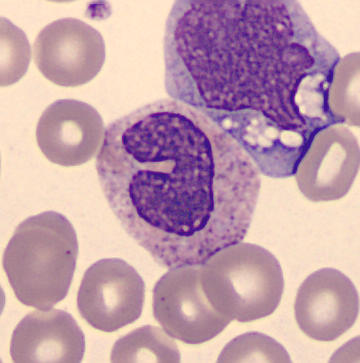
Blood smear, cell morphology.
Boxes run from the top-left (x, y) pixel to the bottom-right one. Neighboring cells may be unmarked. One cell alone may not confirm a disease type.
Metamyelocyte: (94, 97) to (259, 270)
Monocyte: (155, 0) to (335, 175)